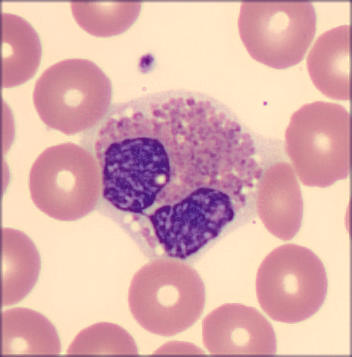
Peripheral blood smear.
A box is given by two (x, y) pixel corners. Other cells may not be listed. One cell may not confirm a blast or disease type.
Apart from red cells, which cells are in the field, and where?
Eosinophil: (92, 86)-(260, 263)